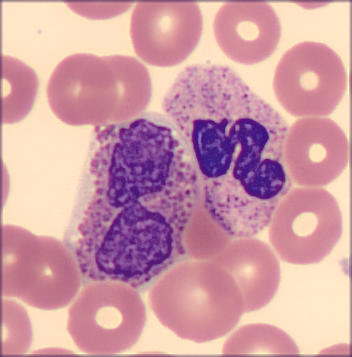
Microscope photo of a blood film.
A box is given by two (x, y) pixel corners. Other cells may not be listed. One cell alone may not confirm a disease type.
Eosinophil: (62, 115)-(198, 288)
Eosinophil: (162, 63)-(290, 241)